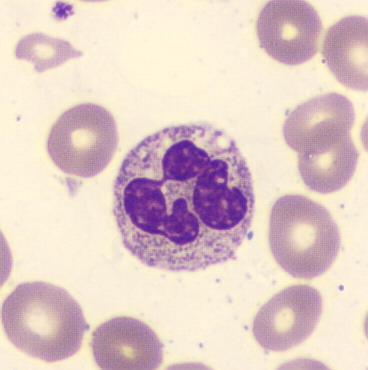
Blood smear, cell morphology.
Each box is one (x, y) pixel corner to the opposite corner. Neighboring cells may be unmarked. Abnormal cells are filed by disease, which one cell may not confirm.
Neutrophil: (110, 119) to (257, 275)